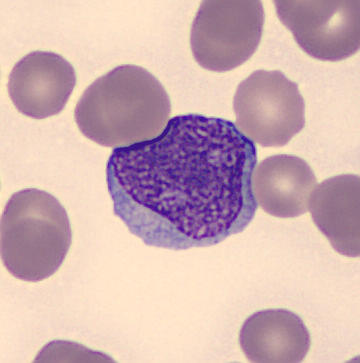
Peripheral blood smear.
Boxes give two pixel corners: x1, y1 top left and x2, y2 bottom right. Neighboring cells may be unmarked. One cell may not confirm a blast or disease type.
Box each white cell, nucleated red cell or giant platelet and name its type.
Myeloblast: x1=104 y1=113 x2=260 y2=253